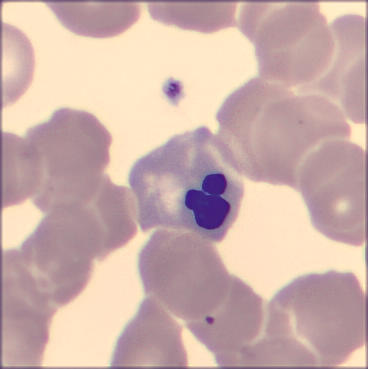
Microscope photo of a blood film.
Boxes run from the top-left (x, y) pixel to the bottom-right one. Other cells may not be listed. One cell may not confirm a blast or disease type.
Erythroblast: (129, 125) to (245, 244)